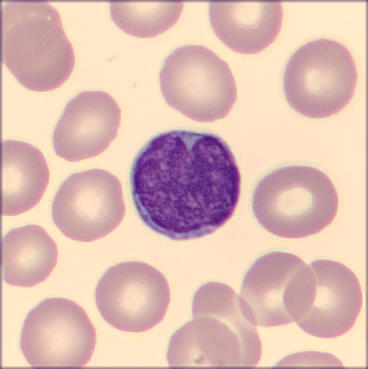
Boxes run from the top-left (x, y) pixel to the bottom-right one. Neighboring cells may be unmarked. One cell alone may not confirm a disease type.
Stained blood film.
Lymphocyte: (128, 127) to (242, 241)